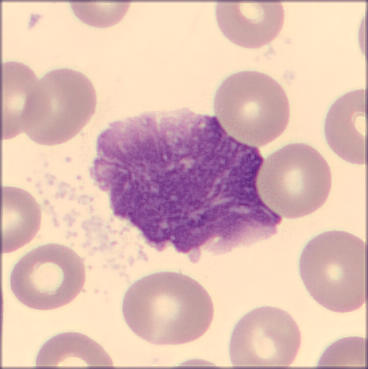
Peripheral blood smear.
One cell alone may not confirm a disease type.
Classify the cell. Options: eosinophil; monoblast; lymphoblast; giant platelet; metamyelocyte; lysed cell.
Lysed cell.